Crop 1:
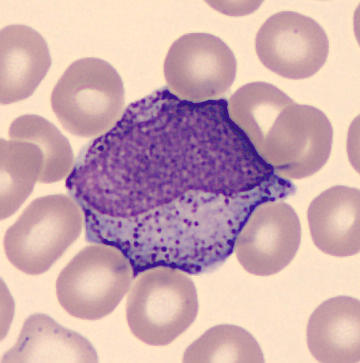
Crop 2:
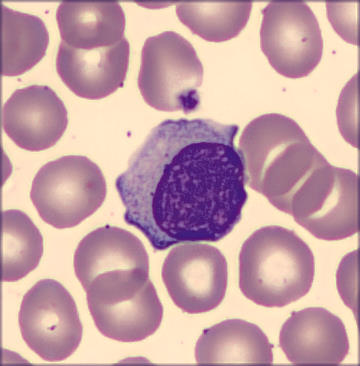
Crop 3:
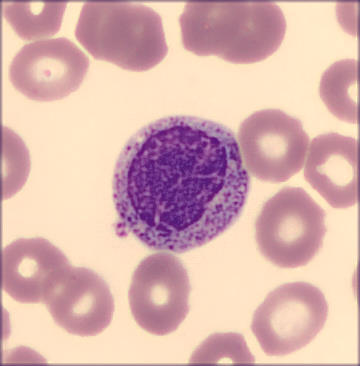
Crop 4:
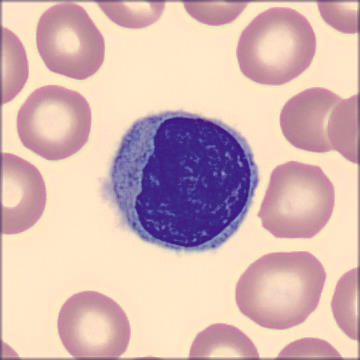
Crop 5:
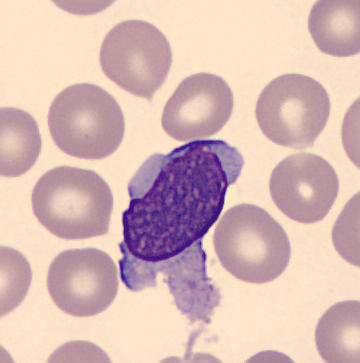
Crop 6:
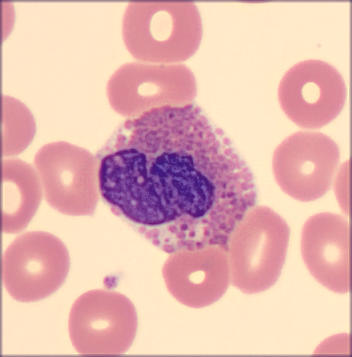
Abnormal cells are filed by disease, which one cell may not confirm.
Stained blood films; one typed cell per picture, not always from one patient.
Crop 1: promyelocyte
Crop 2: large granular lymphocyte
Crop 3: myelocyte
Crop 4: Sézary cell
Crop 5: hyperbasophilic/activated lymphocyte
Crop 6: eosinophil